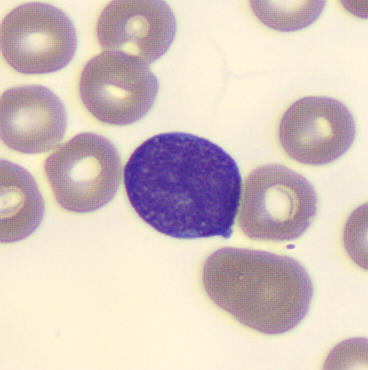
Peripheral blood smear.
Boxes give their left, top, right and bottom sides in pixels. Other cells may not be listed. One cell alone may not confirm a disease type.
Undifferentiated blast: left=120, top=125, right=244, bottom=243